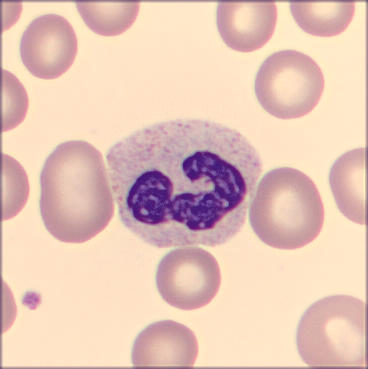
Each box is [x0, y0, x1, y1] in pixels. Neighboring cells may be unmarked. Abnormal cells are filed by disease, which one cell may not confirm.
Peripheral blood smear.
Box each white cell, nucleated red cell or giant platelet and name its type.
Neutrophil: [104, 116, 262, 249]